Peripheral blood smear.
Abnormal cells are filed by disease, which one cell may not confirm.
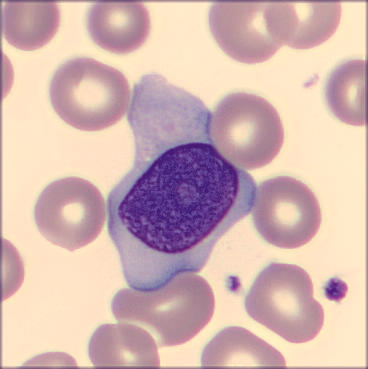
Classified as a hyperbasophilic/activated lymphocyte.